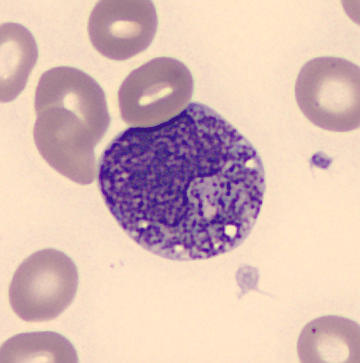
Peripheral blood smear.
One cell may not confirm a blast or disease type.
This is a promyelocyte.